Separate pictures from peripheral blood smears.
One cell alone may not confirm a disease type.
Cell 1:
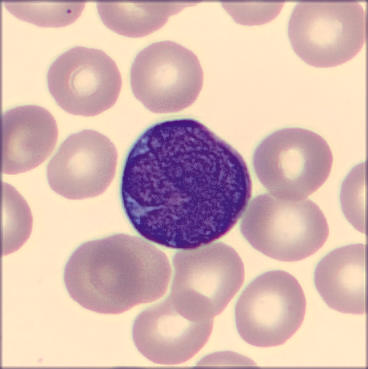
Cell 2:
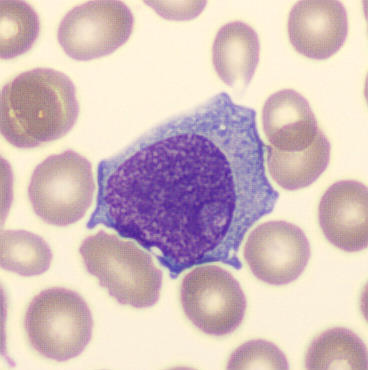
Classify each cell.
Cell 1: lymphoblast
Cell 2: monoblast